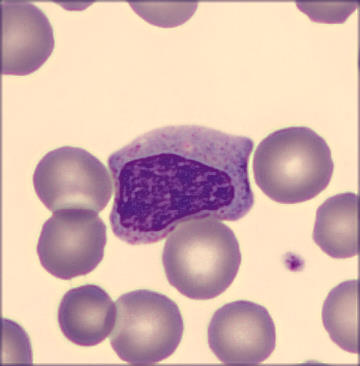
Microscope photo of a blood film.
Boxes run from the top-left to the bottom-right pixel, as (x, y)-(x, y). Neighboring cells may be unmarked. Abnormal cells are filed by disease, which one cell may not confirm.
(101, 127)-(250, 252): myelocyte